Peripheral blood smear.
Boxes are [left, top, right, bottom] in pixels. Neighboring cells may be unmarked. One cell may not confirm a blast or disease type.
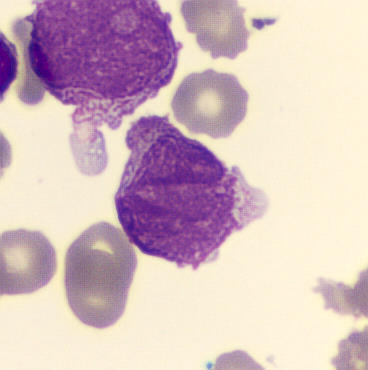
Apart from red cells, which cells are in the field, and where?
Acute promyelocytic leukemia (AML-M3) cell: [18, 0, 182, 125]
Acute promyelocytic leukemia (AML-M3) cell: [110, 116, 266, 270]